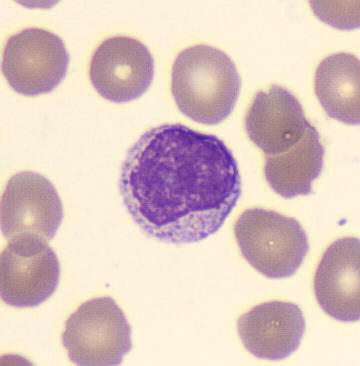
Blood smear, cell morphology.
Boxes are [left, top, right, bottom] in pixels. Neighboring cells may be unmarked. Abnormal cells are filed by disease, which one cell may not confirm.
Large granular lymphocyte: [116, 121, 244, 247]